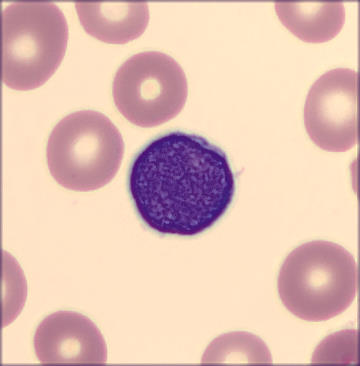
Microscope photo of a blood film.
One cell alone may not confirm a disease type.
Classified as a lymphoblast.